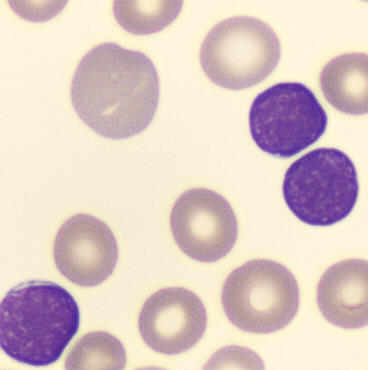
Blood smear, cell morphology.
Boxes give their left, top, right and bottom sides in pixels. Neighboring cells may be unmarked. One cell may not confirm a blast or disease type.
3 cells are marked: follicular lymphoma cell (2) and lysed cell (1).
Lysed cell: left=0, top=283, right=81, bottom=353
Follicular lymphoma cell: left=245, top=81, right=327, bottom=157
Follicular lymphoma cell: left=281, top=146, right=360, bottom=228